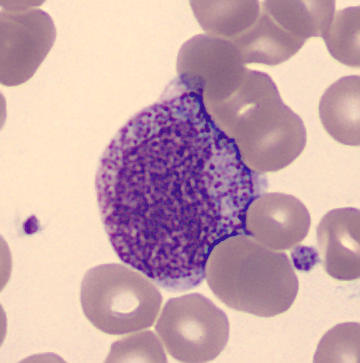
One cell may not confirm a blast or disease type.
Blood smear, cell morphology.
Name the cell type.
Promyelocyte.